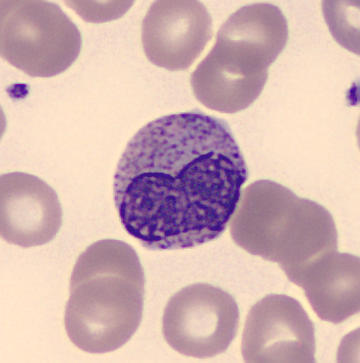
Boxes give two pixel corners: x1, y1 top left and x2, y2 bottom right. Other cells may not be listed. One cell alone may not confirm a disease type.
Microscope photo of a blood film.
Metamyelocyte: x1=110 y1=109 x2=248 y2=252